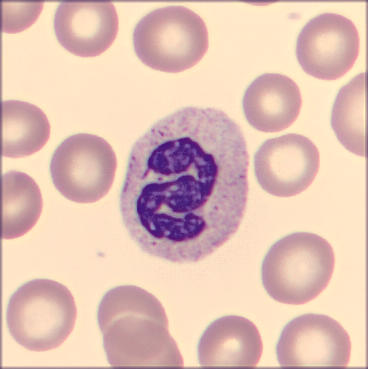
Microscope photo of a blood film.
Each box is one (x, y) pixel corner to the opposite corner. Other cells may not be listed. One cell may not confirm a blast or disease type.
Neutrophil: (119, 103) to (252, 263)